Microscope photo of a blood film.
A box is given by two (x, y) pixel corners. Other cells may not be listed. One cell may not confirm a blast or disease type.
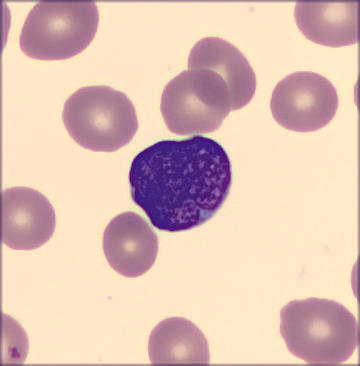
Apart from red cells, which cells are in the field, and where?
Follicular lymphoma cell: (127, 134)-(234, 232)